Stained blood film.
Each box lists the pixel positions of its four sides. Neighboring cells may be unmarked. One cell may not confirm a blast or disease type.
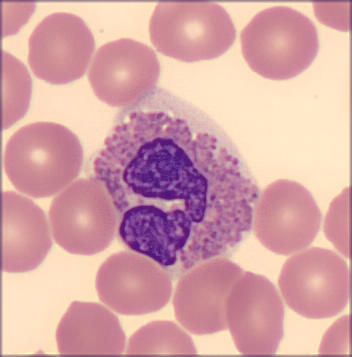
left=91, top=85, right=256, bottom=285: eosinophil